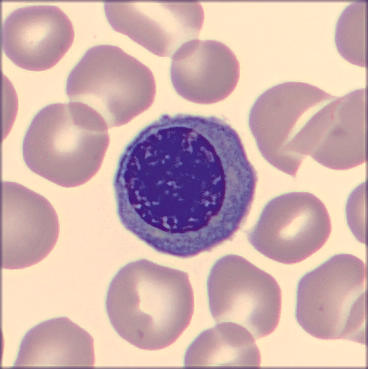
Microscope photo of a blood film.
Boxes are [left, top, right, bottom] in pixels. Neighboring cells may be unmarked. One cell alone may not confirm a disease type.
Erythroblast: [112, 112, 256, 260]